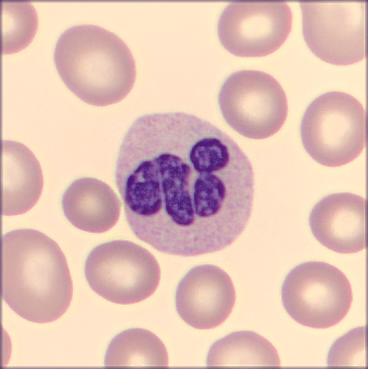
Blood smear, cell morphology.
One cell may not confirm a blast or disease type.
This is a neutrophil.